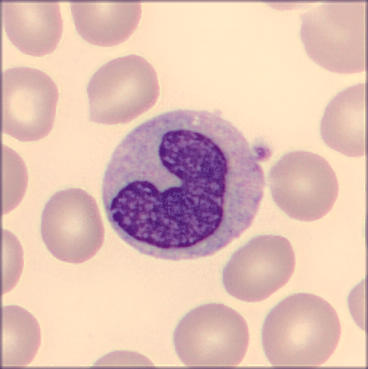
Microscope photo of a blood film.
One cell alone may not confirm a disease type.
Monocyte.